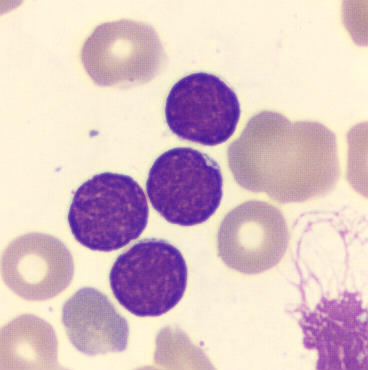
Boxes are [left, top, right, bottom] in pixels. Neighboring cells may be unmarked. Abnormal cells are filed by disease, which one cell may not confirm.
Peripheral blood smear.
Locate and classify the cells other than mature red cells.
Follicular lymphoma cell: [66, 172, 148, 251]
Follicular lymphoma cell: [106, 237, 191, 316]
Follicular lymphoma cell: [144, 145, 224, 227]
Follicular lymphoma cell: [163, 70, 242, 146]
Lysed cell: [294, 227, 368, 370]
5 cells are marked: follicular lymphoma cell (4) and lysed cell (1).